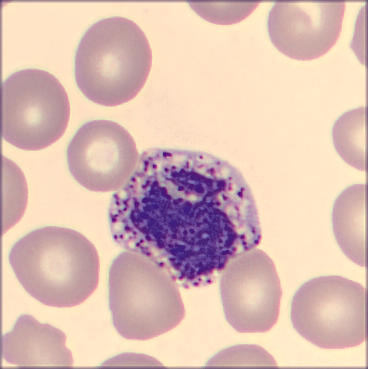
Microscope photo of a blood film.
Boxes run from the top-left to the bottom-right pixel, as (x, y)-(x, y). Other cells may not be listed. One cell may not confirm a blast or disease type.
(106, 143)-(260, 288): basophil